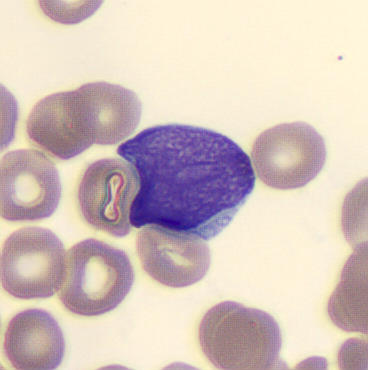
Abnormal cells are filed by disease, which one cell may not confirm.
Microscope photo of a blood film.
This is an undifferentiated blast.